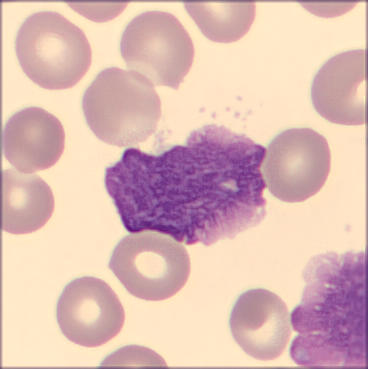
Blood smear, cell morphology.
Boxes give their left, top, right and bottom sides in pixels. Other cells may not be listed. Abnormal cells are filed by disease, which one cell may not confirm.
left=102, top=123, right=268, bottom=249: lysed cell